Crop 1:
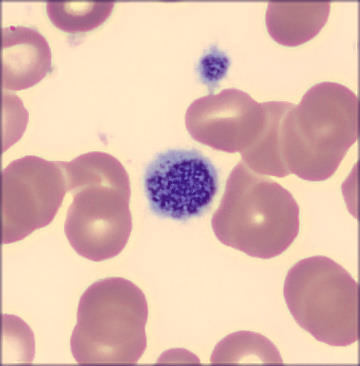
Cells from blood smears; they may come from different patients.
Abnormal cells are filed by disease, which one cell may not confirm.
Giant platelet.
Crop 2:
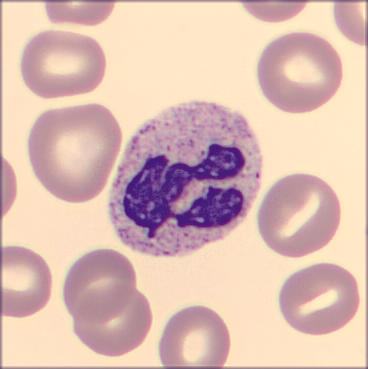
Neutrophil.